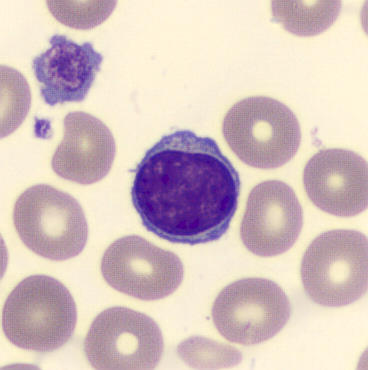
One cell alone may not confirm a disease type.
Stained blood film.
Classified as a lymphocyte.